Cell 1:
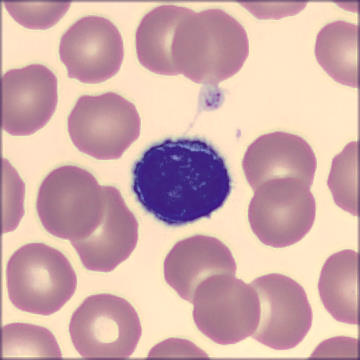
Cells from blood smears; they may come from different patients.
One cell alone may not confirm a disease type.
Chronic lymphocytic leukemia cell.
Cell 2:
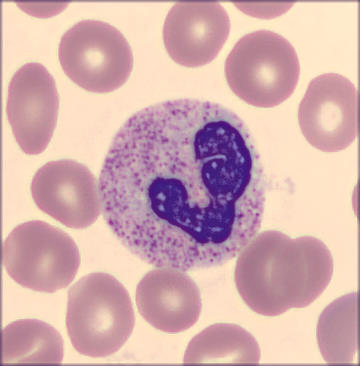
Neutrophil.
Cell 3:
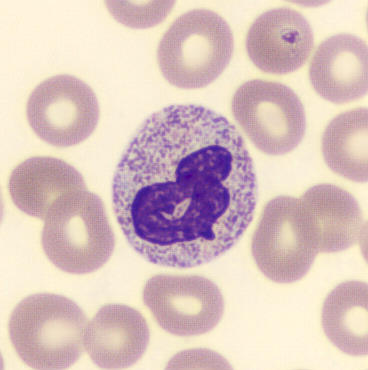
Neutrophil.
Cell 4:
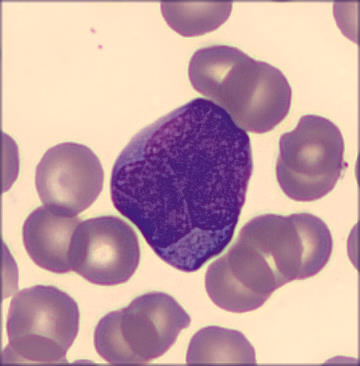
Acute promyelocytic leukemia (AML-M3) cell.
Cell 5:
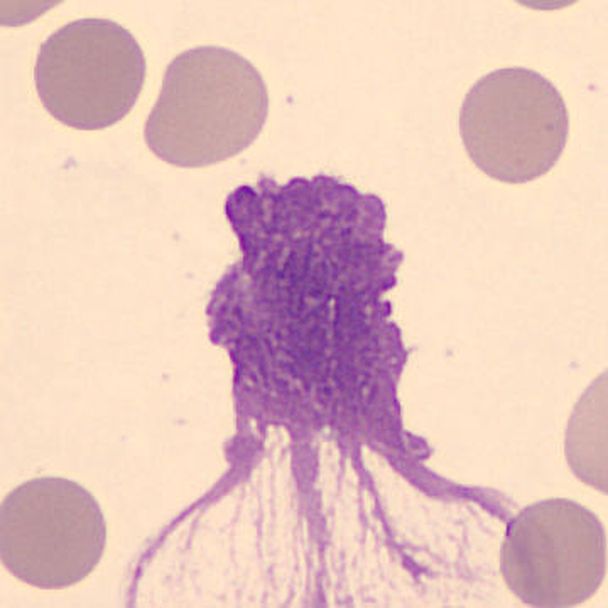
Lysed cell.
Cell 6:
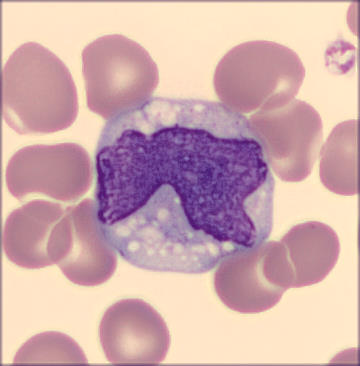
Monocyte.